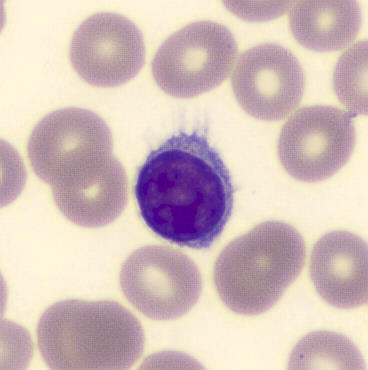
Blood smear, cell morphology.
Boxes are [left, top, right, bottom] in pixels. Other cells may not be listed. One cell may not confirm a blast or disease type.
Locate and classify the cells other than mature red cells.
Lymphocyte: [133, 129, 237, 250]